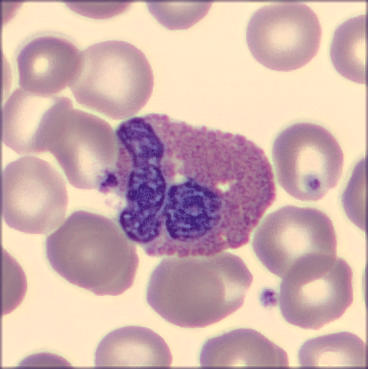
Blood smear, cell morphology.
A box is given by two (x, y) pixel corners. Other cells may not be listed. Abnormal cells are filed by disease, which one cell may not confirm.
Eosinophil: (108, 109)-(276, 260)